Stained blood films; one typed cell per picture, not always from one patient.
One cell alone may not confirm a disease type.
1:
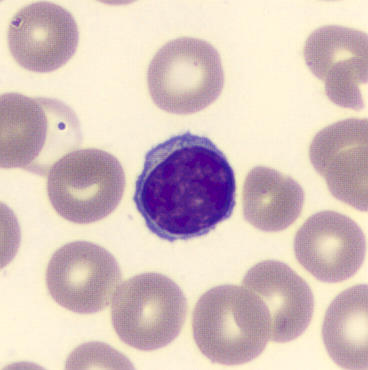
Lymphocyte.
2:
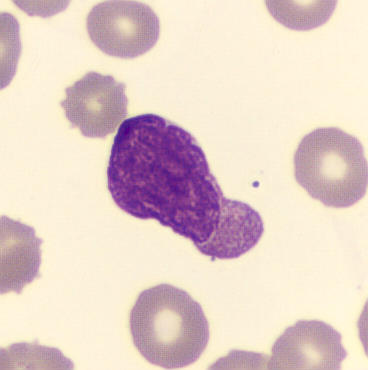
Acute promyelocytic leukemia (AML-M3) cell.
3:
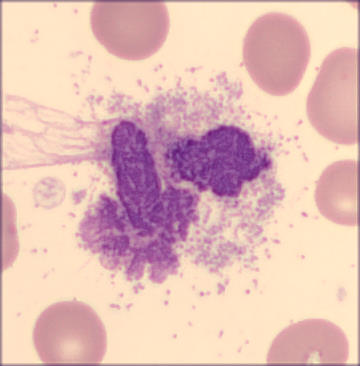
Lysed cell.
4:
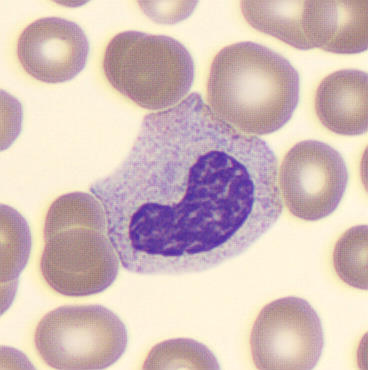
Metamyelocyte.